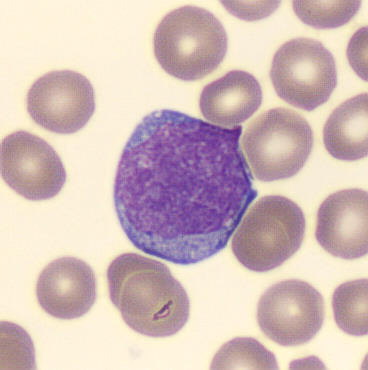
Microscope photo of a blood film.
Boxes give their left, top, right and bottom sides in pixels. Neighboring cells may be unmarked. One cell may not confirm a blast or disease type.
left=108, top=107, right=257, bottom=268: undifferentiated blast